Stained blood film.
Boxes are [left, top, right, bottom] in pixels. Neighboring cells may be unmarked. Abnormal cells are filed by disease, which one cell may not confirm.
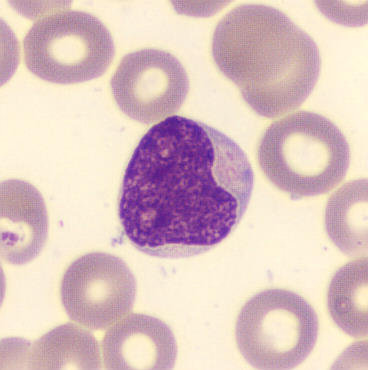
[114, 115, 255, 249]: myeloblast